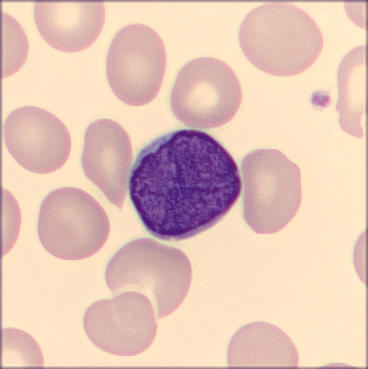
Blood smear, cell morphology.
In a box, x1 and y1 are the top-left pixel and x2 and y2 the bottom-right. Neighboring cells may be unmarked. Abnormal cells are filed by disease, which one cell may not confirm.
Sézary cell: x1=128 y1=127 x2=241 y2=240